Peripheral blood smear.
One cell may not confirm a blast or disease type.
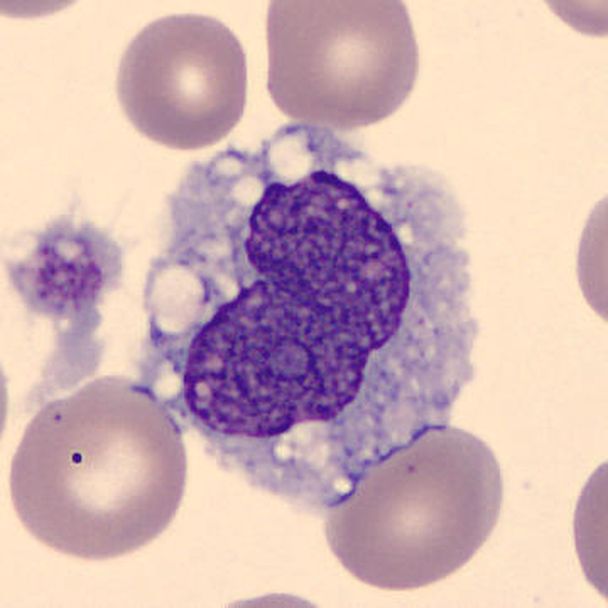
The cell is a monocyte.